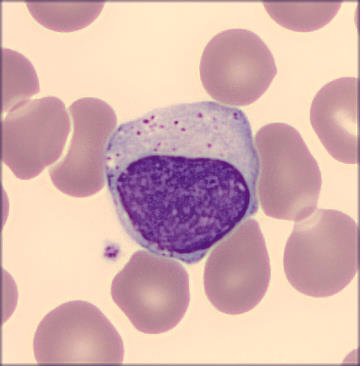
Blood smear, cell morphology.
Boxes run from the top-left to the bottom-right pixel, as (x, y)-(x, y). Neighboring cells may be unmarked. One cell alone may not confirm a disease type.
(104, 101)-(260, 266): large granular lymphocyte